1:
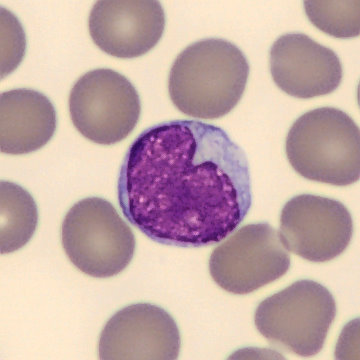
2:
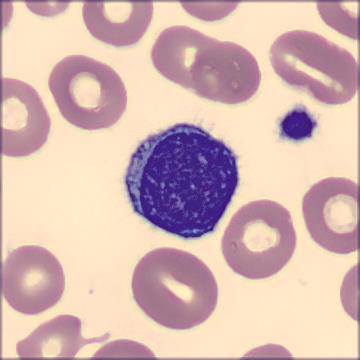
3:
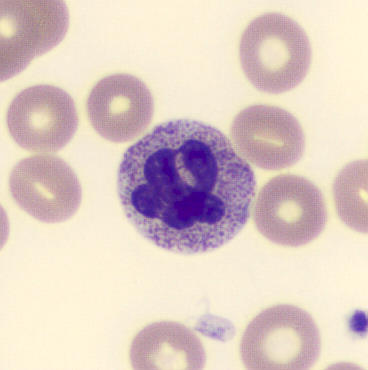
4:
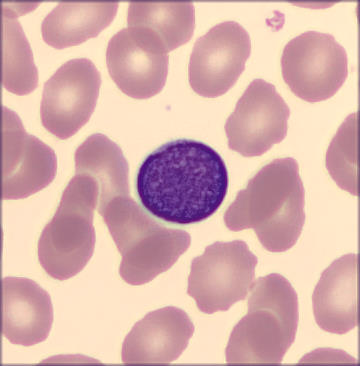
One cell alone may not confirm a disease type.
Cells from blood smears; they may come from different patients.
1: follicular lymphoma cell
2: lymphocyte
3: neutrophil
4: lymphoblast